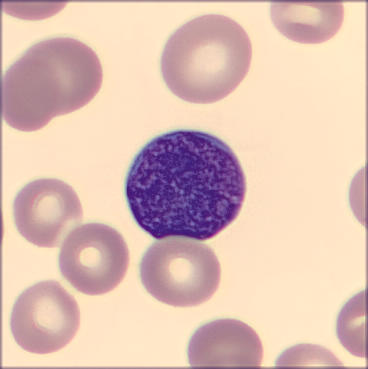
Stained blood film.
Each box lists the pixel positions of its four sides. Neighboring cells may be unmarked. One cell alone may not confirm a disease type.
Lymphoblast: left=122, top=127, right=247, bottom=241